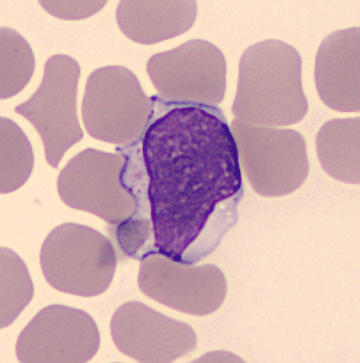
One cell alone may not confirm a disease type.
Blood smear, cell morphology.
Cell type: large granular lymphocyte.